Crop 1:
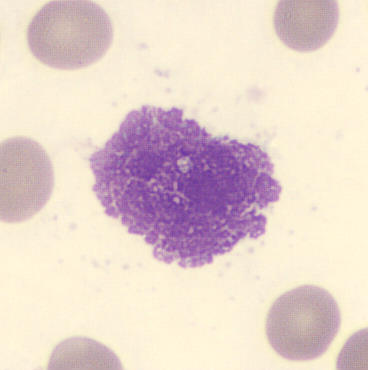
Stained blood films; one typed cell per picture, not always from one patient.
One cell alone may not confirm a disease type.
Lysed cell.
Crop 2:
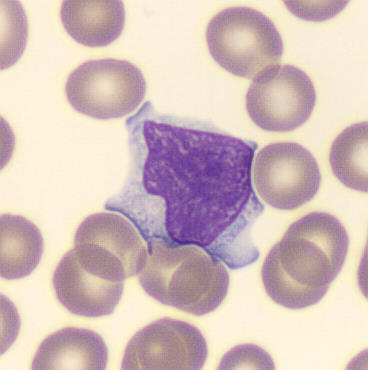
Hyperbasophilic/activated lymphocyte.